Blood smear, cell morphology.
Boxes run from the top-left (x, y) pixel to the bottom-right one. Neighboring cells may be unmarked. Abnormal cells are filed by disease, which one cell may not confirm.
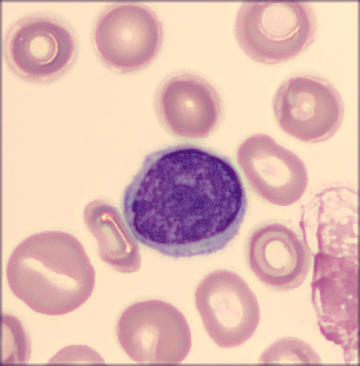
(122, 141) to (248, 260): chronic lymphocytic leukemia cell